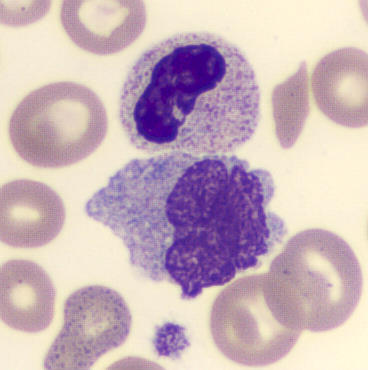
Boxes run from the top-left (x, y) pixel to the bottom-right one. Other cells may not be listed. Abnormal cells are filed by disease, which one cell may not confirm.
Peripheral blood smear.
Monocyte: (85, 141) to (279, 300)